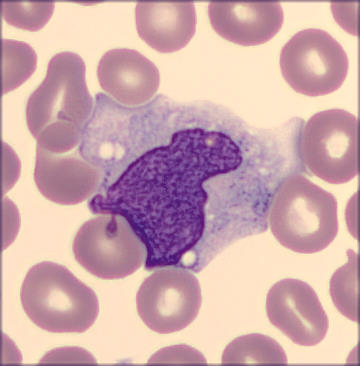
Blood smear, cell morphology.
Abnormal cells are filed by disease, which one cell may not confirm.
Cell type: monocyte.